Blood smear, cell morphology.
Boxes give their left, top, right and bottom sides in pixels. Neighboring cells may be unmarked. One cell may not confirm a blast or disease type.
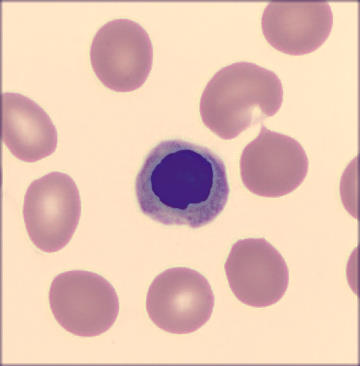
Erythroblast: left=133, top=136, right=233, bottom=228